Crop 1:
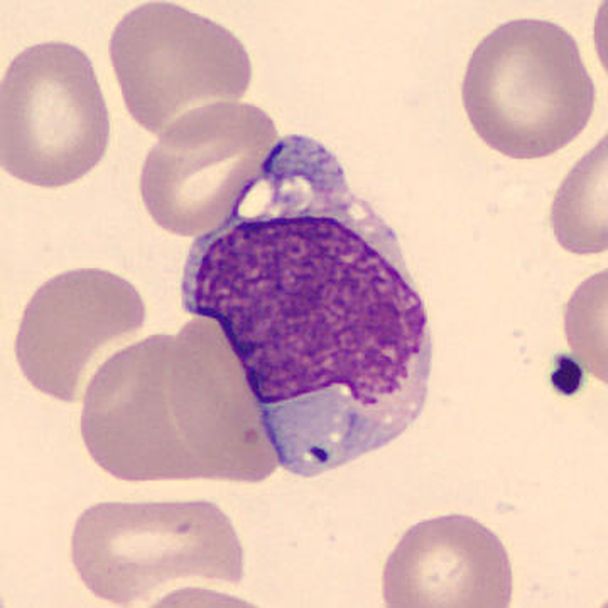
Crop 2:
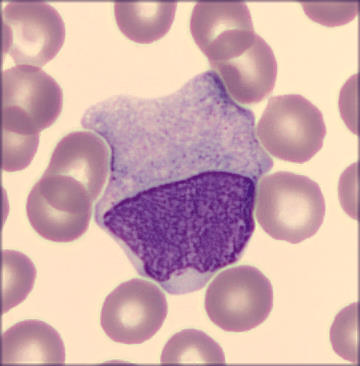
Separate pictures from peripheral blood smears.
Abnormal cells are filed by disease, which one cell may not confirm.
Crop 1: myeloblast
Crop 2: monocyte